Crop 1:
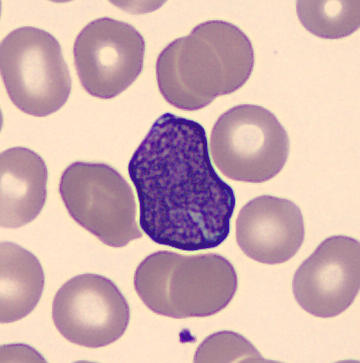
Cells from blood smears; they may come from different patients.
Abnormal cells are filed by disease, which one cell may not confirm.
Lymphoblast.
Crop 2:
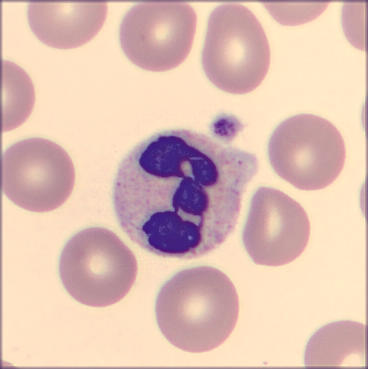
Neutrophil.
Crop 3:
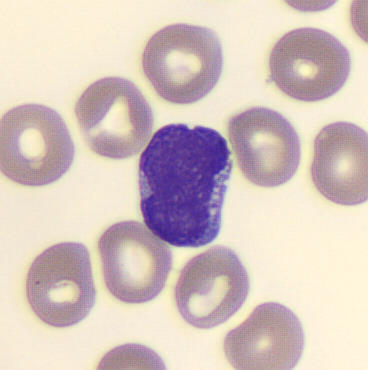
Myeloblast.